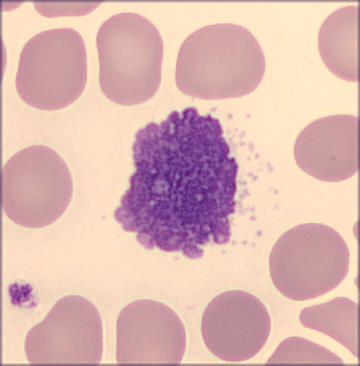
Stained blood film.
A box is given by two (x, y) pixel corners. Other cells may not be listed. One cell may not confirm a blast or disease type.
Lysed cell: (115, 105)-(241, 258)